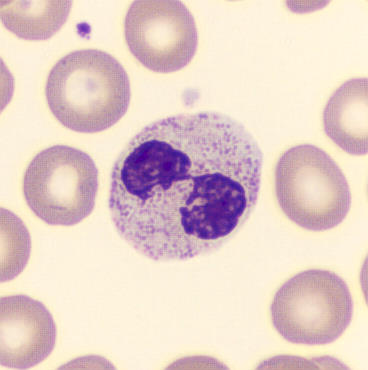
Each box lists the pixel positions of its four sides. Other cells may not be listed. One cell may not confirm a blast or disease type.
Peripheral blood smear.
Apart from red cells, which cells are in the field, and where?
Neutrophil: left=106, top=106, right=265, bottom=262